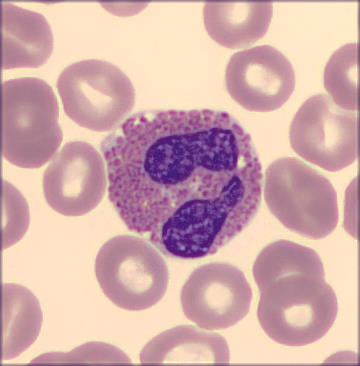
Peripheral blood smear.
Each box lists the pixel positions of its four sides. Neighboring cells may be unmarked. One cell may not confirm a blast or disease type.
left=101, top=103, right=265, bottom=259: eosinophil